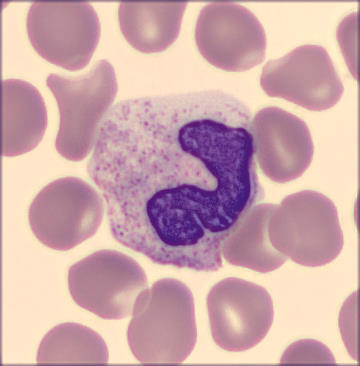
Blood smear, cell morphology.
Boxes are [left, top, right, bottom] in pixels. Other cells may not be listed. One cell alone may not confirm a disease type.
Neutrophil: [87, 88, 258, 274]